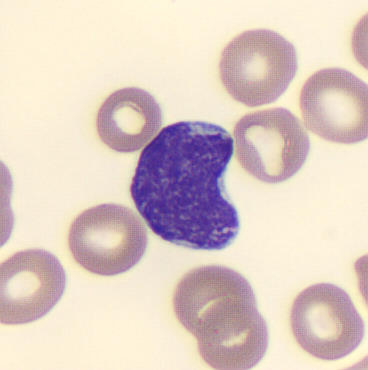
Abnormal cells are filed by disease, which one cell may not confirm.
Stained blood film.
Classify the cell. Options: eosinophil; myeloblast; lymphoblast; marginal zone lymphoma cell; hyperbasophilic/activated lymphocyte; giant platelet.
Lymphoblast.